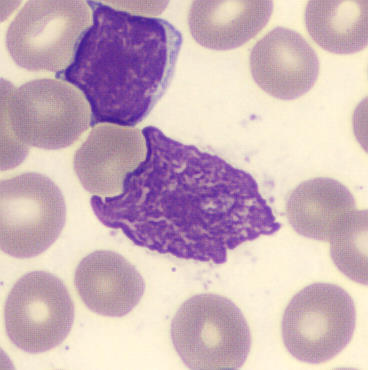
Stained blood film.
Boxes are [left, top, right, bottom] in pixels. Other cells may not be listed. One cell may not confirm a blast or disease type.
Lymphocyte: [45, 12, 166, 138]
Lysed cell: [89, 126, 278, 266]